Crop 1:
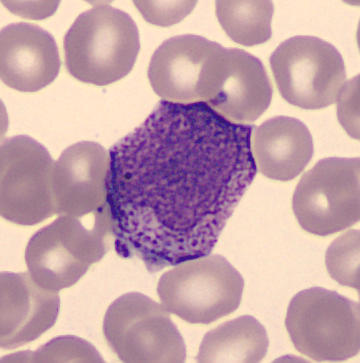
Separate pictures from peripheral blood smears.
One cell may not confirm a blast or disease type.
Promyelocyte.
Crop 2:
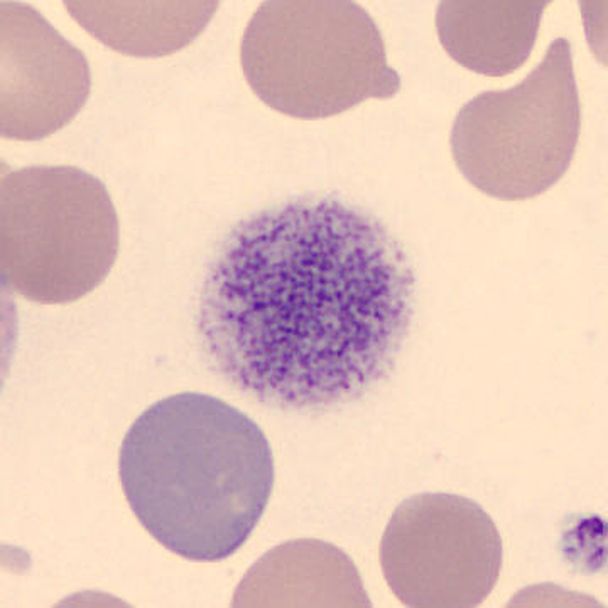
Giant platelet.
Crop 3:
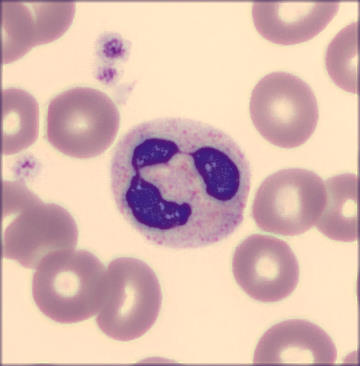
Neutrophil.
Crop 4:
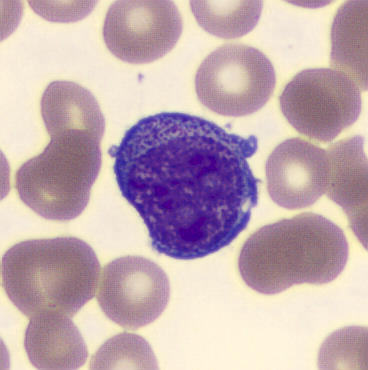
Monoblast.